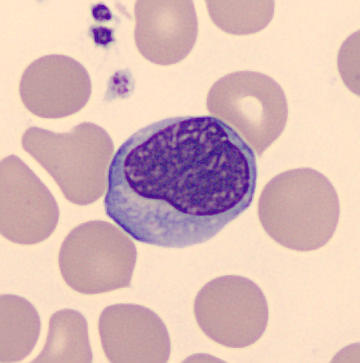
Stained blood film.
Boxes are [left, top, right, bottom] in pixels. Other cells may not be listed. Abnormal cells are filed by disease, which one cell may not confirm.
[102, 114, 258, 252]: hyperbasophilic/activated lymphocyte